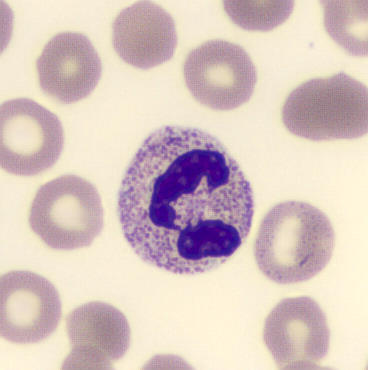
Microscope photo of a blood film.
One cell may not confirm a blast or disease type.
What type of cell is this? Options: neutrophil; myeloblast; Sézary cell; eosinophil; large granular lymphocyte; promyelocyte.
This is a neutrophil.